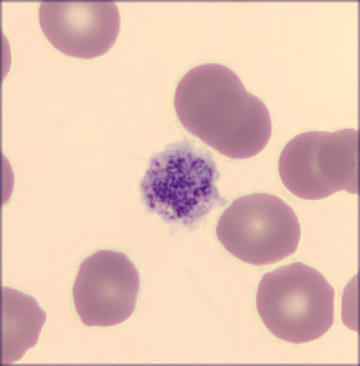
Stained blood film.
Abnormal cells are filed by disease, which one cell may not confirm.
This is a giant platelet.